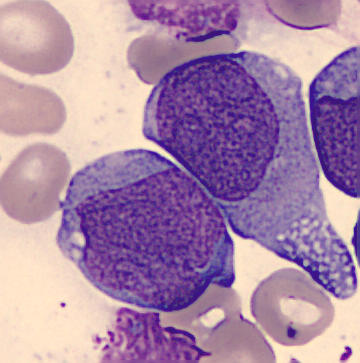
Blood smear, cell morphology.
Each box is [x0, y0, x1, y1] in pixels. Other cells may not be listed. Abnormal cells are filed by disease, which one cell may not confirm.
[42, 127, 234, 304]: myeloblast
[149, 42, 336, 295]: myeloblast